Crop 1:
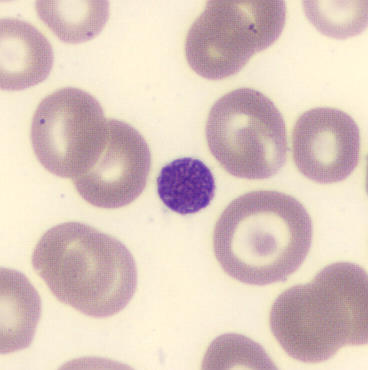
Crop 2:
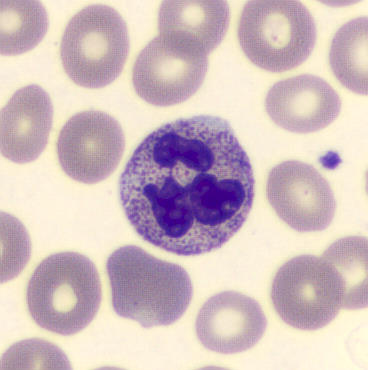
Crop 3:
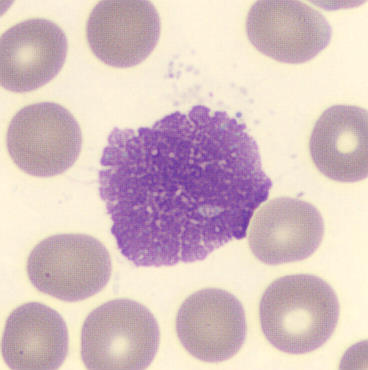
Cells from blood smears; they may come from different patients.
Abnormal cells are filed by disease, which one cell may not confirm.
Crop 1: giant platelet
Crop 2: neutrophil
Crop 3: lysed cell